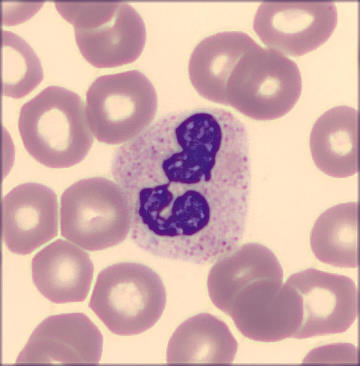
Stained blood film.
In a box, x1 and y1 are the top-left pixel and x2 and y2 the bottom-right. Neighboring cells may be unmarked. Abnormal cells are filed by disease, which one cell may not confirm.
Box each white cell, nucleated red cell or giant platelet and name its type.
Neutrophil: x1=111 y1=107 x2=253 y2=266